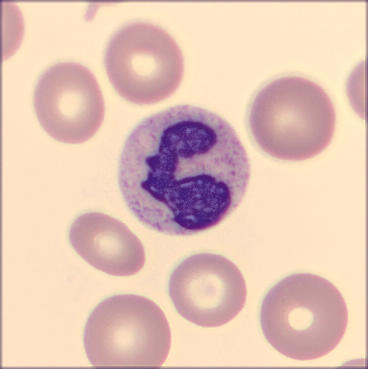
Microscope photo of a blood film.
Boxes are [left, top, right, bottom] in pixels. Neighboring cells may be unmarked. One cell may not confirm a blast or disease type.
Neutrophil: [115, 103, 250, 238]